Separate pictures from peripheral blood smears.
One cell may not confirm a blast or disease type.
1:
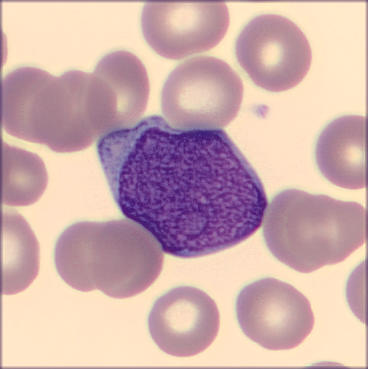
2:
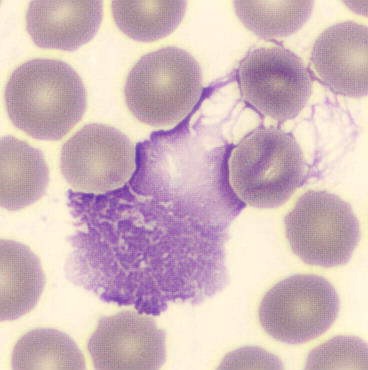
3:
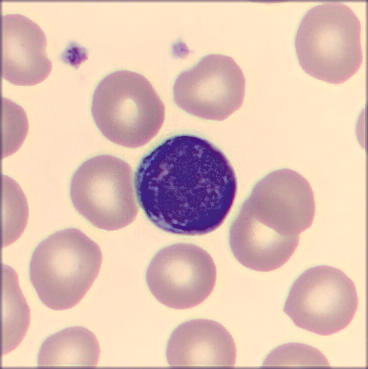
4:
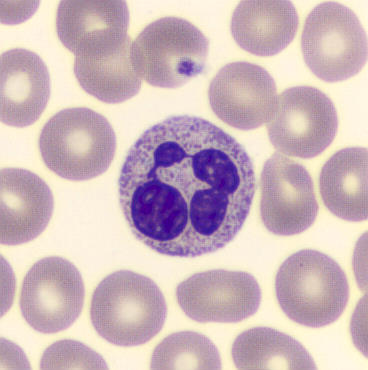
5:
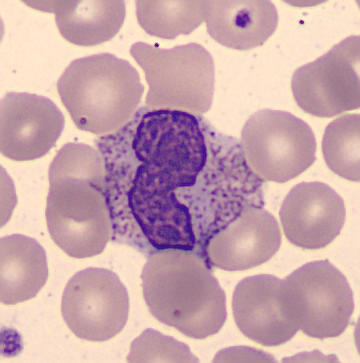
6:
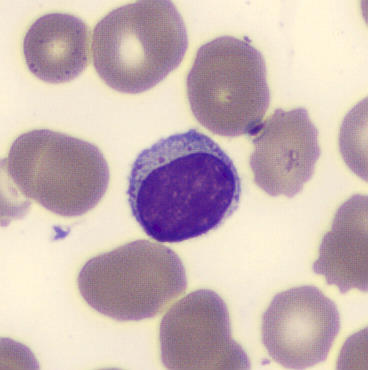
1: myeloblast
2: lysed cell
3: chronic lymphocytic leukemia cell
4: neutrophil
5: metamyelocyte
6: lymphocyte